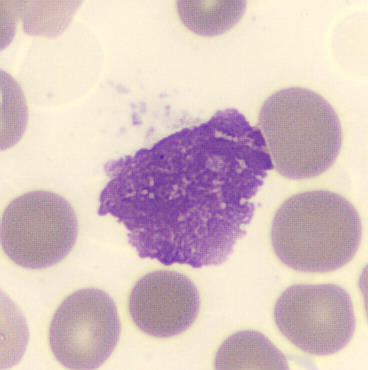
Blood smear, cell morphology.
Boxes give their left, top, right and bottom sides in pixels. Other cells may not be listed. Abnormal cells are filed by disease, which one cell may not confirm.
Lysed cell: left=96, top=108, right=272, bottom=270